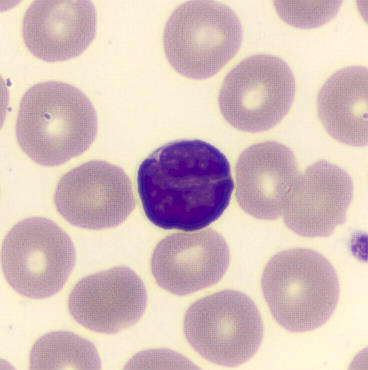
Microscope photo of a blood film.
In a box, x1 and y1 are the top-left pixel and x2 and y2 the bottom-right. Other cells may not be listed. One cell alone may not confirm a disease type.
Follicular lymphoma cell: x1=136 y1=135 x2=233 y2=230